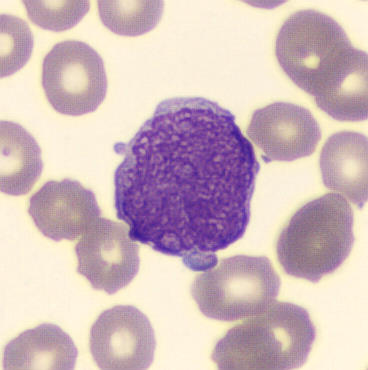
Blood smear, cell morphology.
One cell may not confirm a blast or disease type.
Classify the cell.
This is an acute promyelocytic leukemia (AML-M3) cell.